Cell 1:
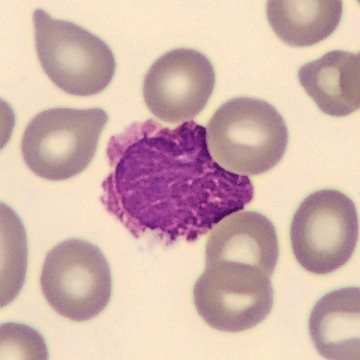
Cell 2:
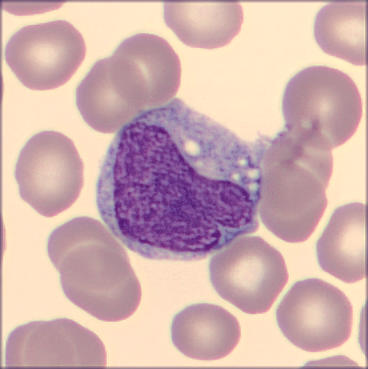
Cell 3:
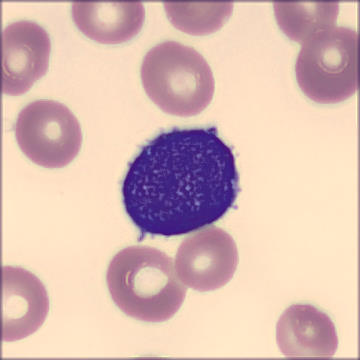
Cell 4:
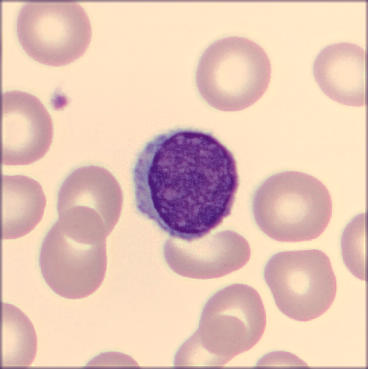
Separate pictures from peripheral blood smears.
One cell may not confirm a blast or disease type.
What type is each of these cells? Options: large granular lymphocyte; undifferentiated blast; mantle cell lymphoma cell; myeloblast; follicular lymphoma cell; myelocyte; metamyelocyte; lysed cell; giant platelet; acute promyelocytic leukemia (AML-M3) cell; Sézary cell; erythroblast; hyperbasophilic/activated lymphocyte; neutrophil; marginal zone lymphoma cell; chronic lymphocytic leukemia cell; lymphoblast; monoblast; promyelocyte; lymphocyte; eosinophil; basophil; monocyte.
Cell 1: lysed cell
Cell 2: monocyte
Cell 3: undifferentiated blast
Cell 4: marginal zone lymphoma cell